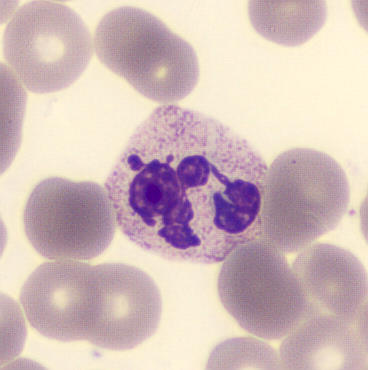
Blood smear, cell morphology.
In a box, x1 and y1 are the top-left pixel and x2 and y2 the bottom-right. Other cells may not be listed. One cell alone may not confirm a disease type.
Neutrophil: x1=104 y1=105 x2=269 y2=267